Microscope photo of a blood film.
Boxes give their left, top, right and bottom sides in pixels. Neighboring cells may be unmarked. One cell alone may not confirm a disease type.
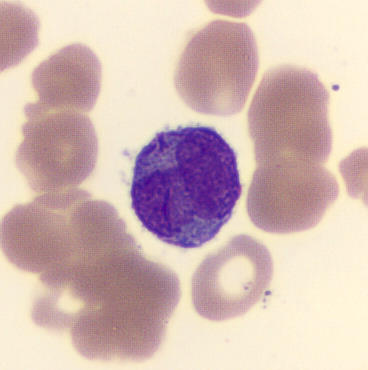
Acute promyelocytic leukemia (AML-M3) cell: left=128, top=121, right=243, bottom=251